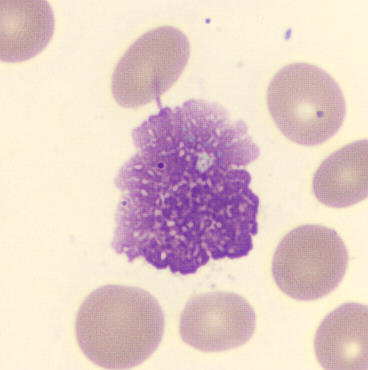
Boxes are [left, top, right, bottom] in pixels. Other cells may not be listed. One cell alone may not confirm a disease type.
Stained blood film.
Lysed cell: [110, 100, 262, 278]